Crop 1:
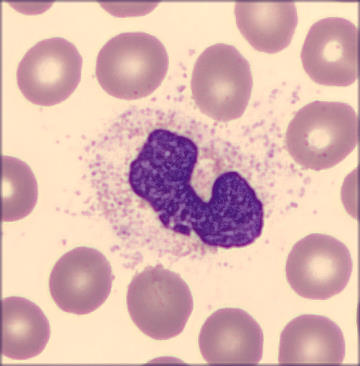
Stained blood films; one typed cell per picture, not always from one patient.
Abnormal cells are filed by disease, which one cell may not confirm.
Lysed cell.
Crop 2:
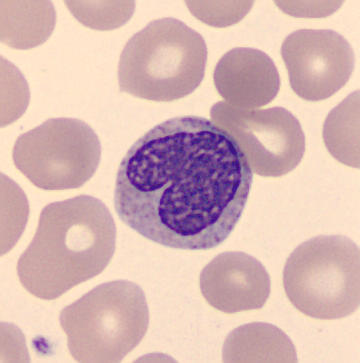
Metamyelocyte.
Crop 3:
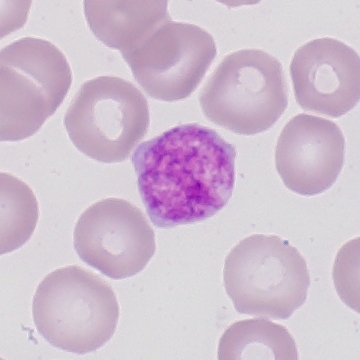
Giant platelet.
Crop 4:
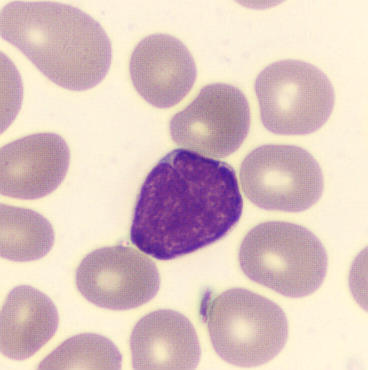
Lymphocyte.